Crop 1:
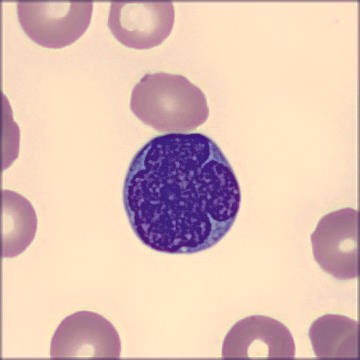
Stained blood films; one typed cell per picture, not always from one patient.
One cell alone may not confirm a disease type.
Undifferentiated blast.
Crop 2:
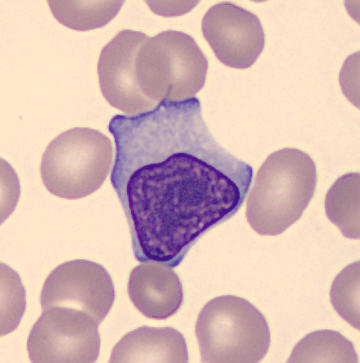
Hyperbasophilic/activated lymphocyte.
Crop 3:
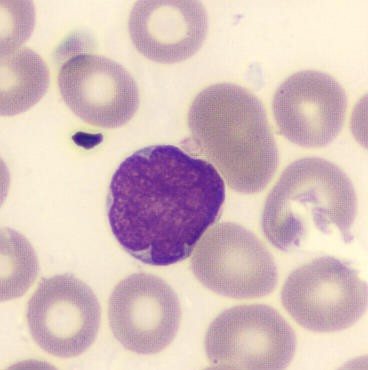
Mantle cell lymphoma cell.
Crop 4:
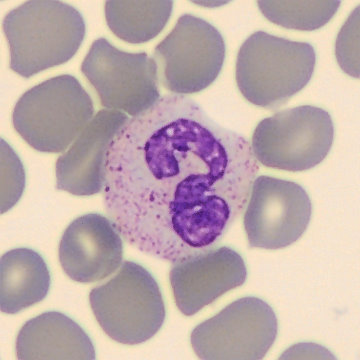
Neutrophil.
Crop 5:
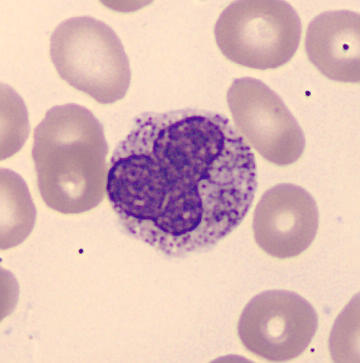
Metamyelocyte.
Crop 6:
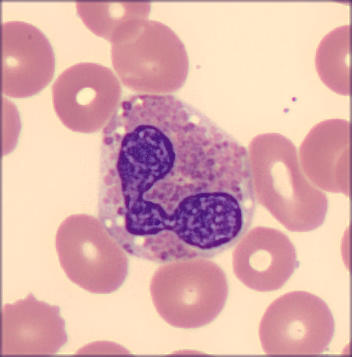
Eosinophil.
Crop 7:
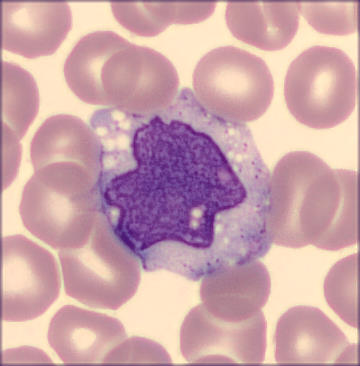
Monocyte.
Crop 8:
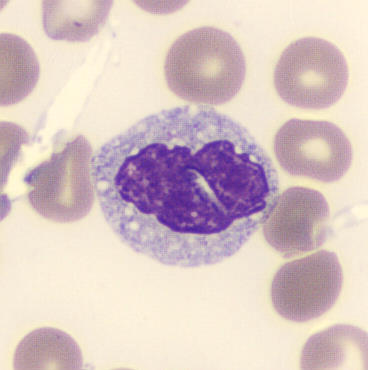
Monocyte.